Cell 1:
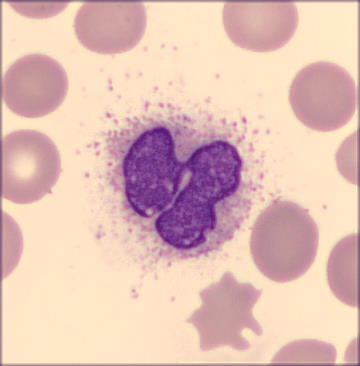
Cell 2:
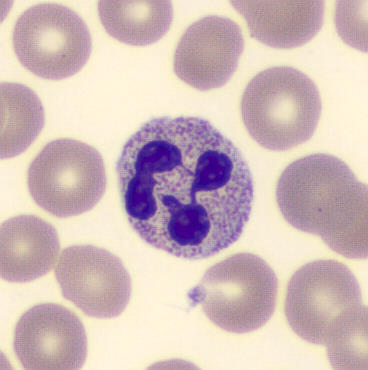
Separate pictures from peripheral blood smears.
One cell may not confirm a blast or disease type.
Cell 1: lysed cell
Cell 2: neutrophil